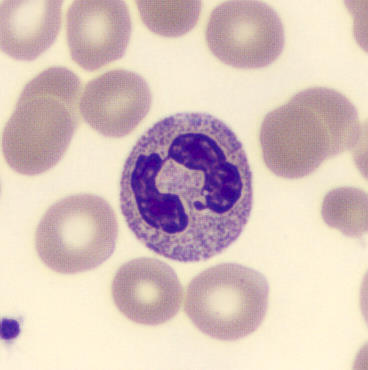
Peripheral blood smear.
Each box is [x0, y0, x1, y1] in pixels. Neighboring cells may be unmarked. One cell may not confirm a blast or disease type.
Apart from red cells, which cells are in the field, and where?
Neutrophil: [117, 108, 258, 264]